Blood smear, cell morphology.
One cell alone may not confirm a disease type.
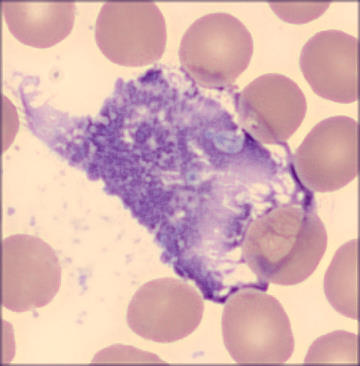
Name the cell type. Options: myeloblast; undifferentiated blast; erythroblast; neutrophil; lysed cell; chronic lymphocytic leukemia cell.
This is a lysed cell.